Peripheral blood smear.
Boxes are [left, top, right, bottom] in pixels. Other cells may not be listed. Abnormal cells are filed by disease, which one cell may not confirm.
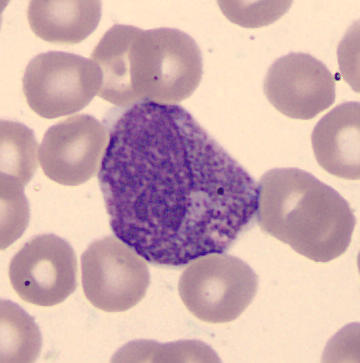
[94, 97, 258, 270]: promyelocyte